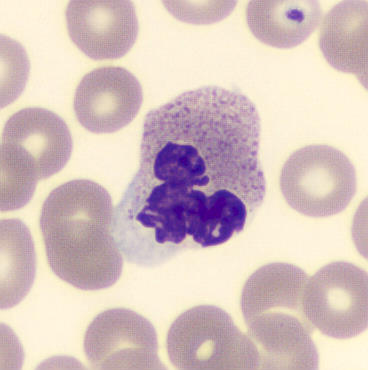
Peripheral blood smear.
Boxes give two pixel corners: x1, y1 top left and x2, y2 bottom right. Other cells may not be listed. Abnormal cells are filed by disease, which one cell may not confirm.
x1=114 y1=83 x2=267 y2=267: neutrophil